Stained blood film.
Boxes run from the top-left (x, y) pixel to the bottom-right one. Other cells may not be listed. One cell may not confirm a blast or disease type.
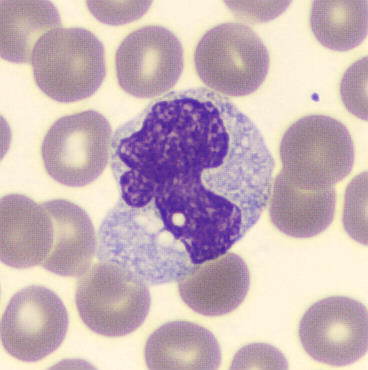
Monocyte: (99, 85) to (274, 288)